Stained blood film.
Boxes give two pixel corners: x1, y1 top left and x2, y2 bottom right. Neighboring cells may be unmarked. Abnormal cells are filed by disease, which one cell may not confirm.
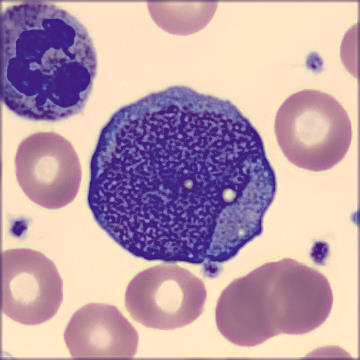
Myeloblast: x1=85 y1=82 x2=277 y2=272